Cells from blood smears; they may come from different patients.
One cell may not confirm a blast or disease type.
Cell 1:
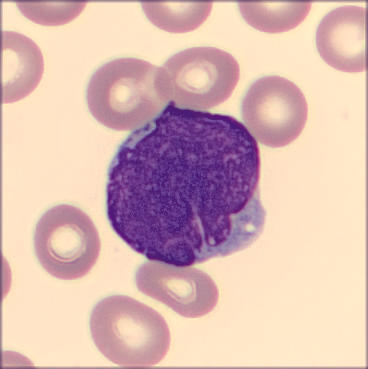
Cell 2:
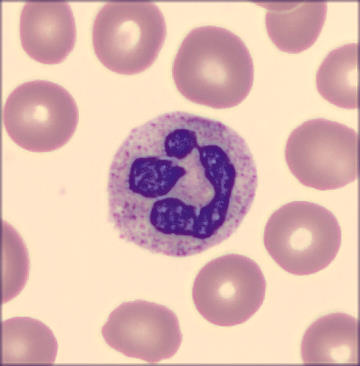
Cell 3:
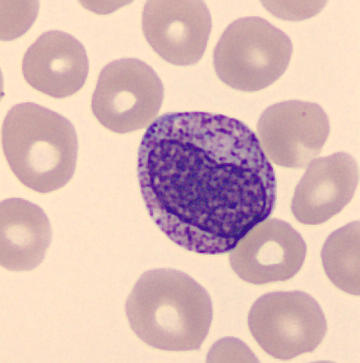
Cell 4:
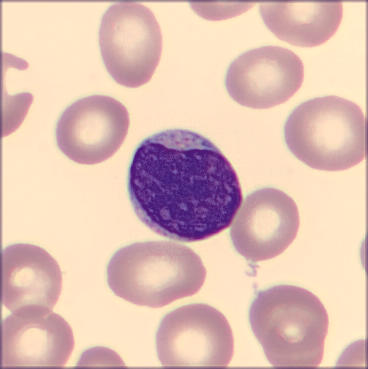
Cell 1: lymphoblast
Cell 2: neutrophil
Cell 3: myelocyte
Cell 4: lymphoblast